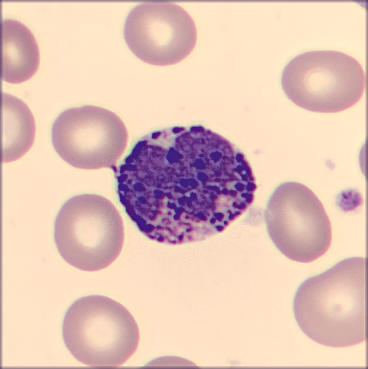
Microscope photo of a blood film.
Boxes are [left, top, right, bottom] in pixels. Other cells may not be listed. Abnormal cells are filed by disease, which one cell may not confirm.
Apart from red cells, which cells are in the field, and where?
Basophil: [114, 122, 257, 246]